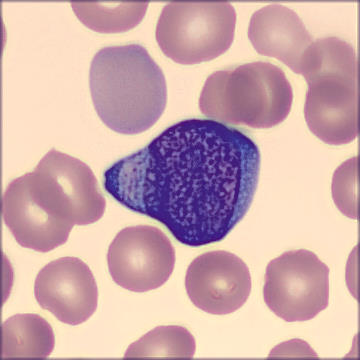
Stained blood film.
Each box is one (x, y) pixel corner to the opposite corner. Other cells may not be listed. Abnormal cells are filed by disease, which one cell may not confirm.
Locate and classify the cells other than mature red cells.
Lymphoblast: (102, 116) to (262, 247)